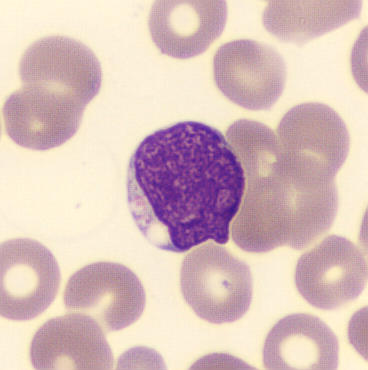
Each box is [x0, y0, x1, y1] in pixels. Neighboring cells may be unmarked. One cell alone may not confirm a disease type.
Stained blood film.
[124, 119, 245, 254]: undifferentiated blast